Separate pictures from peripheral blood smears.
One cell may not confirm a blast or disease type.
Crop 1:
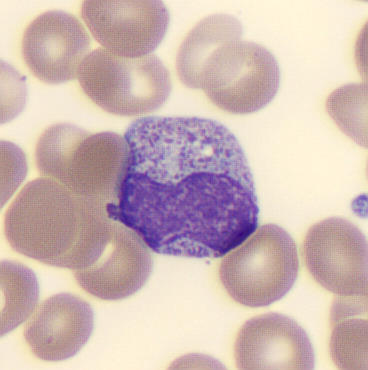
Metamyelocyte.
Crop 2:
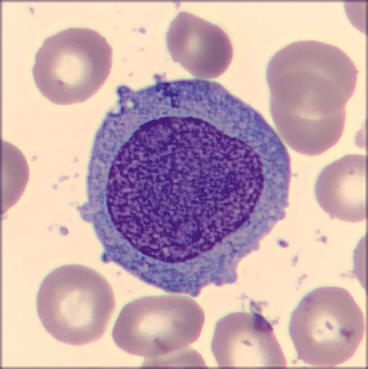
Monoblast.
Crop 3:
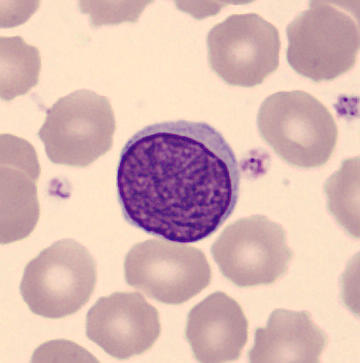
Sézary cell.
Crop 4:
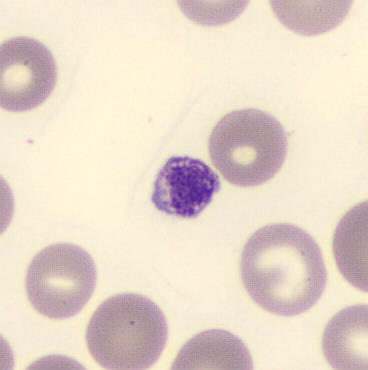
Giant platelet.